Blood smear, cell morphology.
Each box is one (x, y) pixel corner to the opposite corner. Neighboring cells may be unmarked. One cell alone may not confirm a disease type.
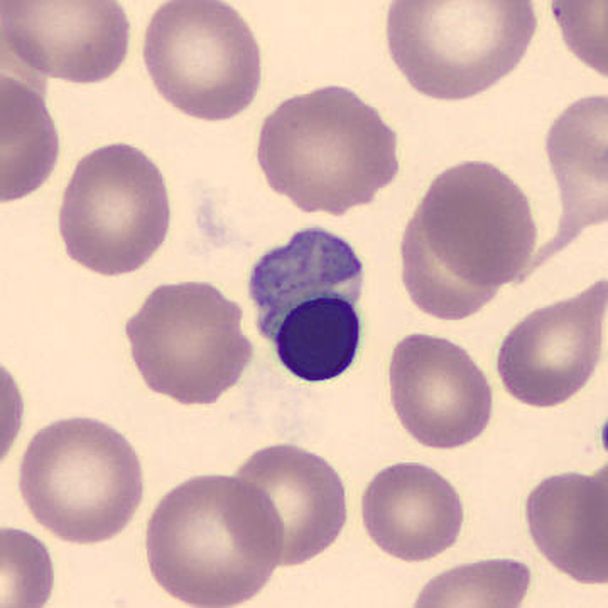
(247, 223) to (371, 382): erythroblast